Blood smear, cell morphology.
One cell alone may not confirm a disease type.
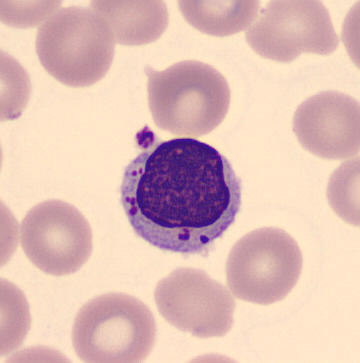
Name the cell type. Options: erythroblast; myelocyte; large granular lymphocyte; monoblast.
Large granular lymphocyte.